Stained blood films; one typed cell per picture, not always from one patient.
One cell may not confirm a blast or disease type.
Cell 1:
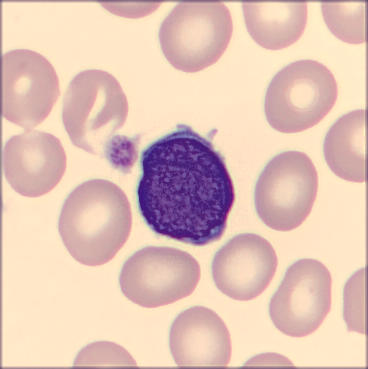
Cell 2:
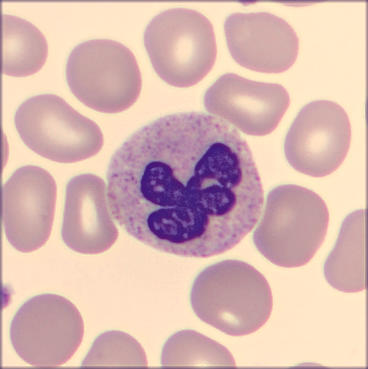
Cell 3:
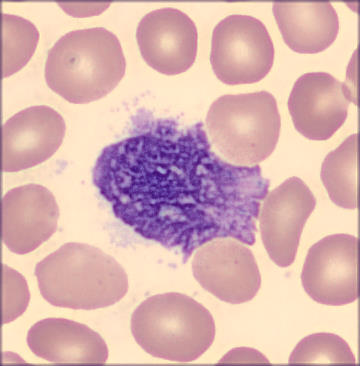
Cell 1: Sézary cell
Cell 2: neutrophil
Cell 3: lysed cell